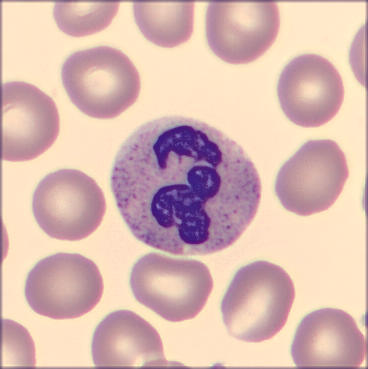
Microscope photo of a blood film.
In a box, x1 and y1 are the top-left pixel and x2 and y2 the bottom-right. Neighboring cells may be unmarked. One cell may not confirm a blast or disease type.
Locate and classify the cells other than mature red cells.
Neutrophil: x1=107 y1=115 x2=261 y2=258